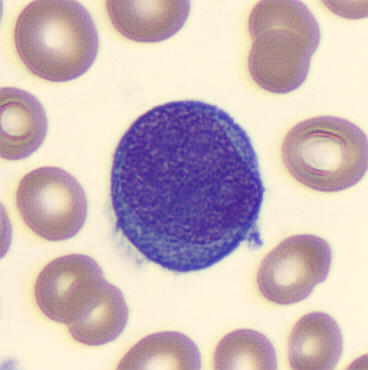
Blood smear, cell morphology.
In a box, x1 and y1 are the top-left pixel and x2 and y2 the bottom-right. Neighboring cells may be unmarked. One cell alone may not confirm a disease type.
Monoblast: x1=104 y1=97 x2=268 y2=276